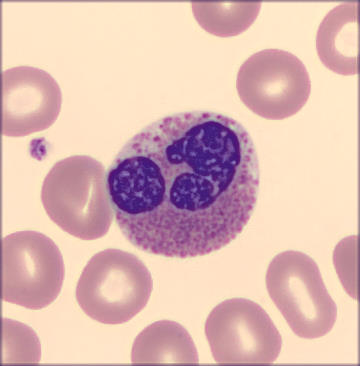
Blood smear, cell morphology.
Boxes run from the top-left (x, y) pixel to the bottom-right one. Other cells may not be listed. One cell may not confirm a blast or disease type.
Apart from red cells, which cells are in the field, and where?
Eosinophil: (104, 108) to (261, 260)